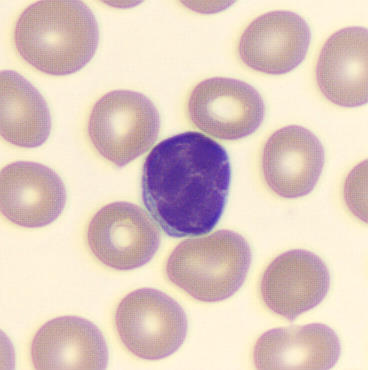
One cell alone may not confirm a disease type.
Peripheral blood smear.
Chronic lymphocytic leukemia cell.